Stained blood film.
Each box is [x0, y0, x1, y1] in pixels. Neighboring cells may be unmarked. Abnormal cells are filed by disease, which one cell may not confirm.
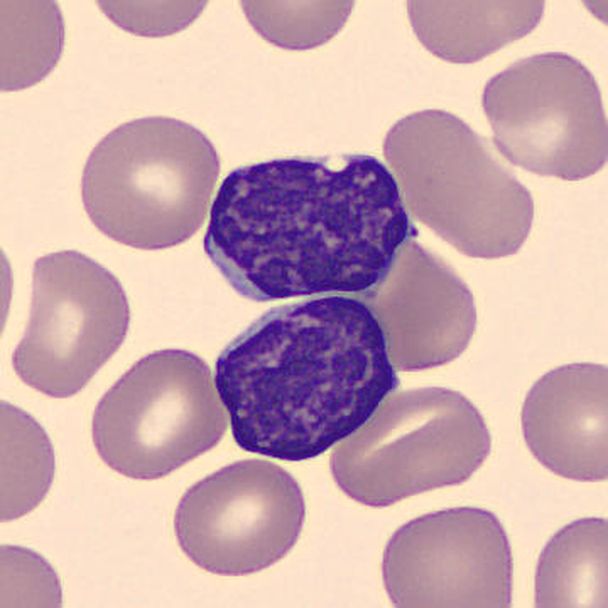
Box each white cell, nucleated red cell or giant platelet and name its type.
Chronic lymphocytic leukemia cell: [205, 150, 410, 303]
Chronic lymphocytic leukemia cell: [213, 291, 402, 461]